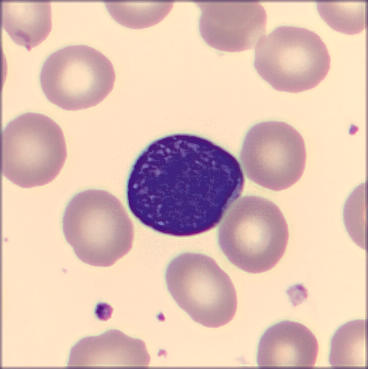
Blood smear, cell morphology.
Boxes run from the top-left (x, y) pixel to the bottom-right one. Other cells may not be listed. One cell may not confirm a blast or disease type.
Lymphoblast: (124, 131) to (243, 238)